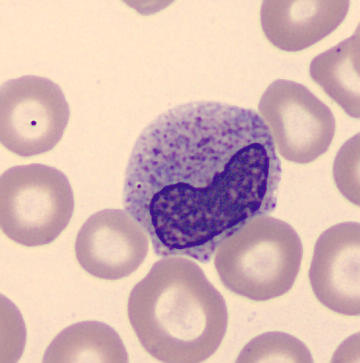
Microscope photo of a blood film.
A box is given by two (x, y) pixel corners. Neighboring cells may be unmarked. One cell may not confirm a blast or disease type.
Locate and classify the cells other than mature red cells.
Metamyelocyte: (121, 100)-(281, 263)